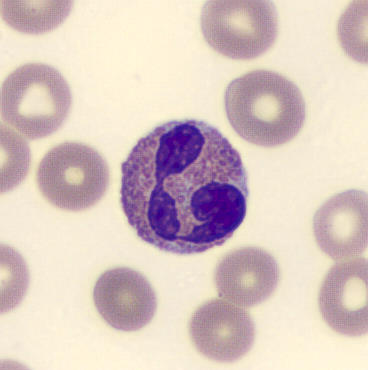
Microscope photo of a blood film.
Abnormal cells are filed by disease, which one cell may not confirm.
The cell is an eosinophil.